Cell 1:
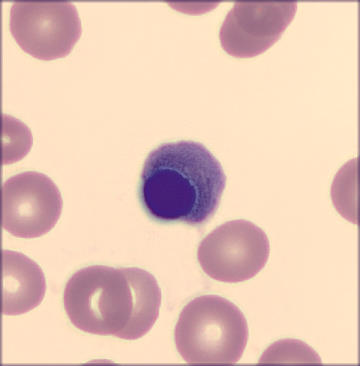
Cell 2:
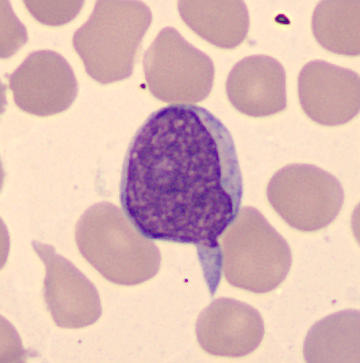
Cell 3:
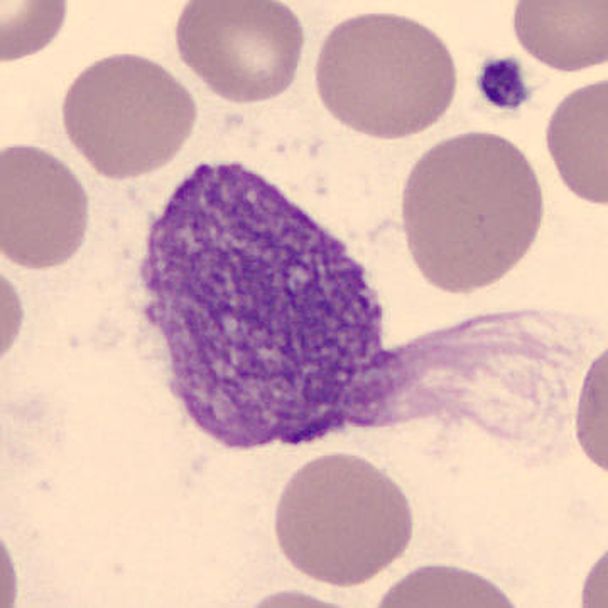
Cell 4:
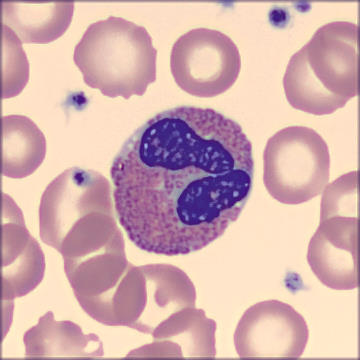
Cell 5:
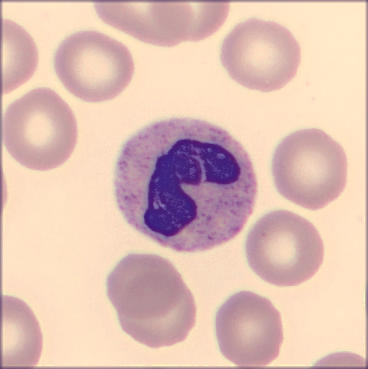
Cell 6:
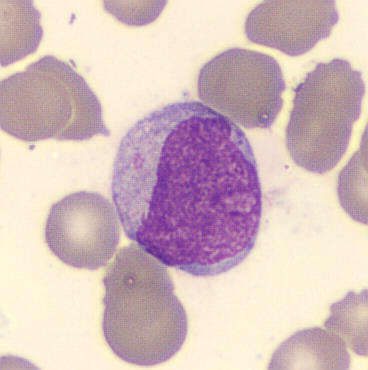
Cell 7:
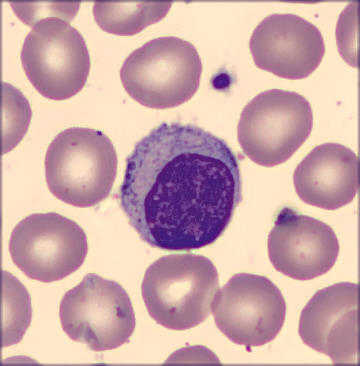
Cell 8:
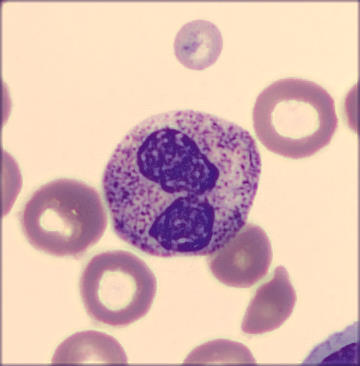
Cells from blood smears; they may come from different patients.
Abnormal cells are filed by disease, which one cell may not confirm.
Cell 1: erythroblast
Cell 2: mantle cell lymphoma cell
Cell 3: lysed cell
Cell 4: eosinophil
Cell 5: neutrophil
Cell 6: monoblast
Cell 7: large granular lymphocyte
Cell 8: neutrophil